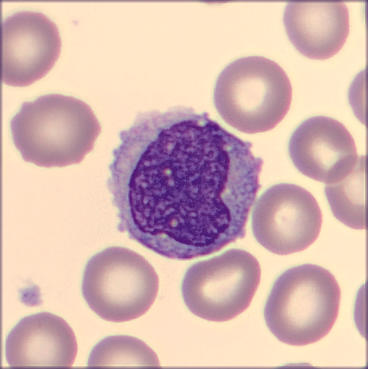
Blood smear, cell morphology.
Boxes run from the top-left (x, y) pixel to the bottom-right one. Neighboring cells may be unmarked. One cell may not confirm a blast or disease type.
(107, 104) to (262, 259): monocyte